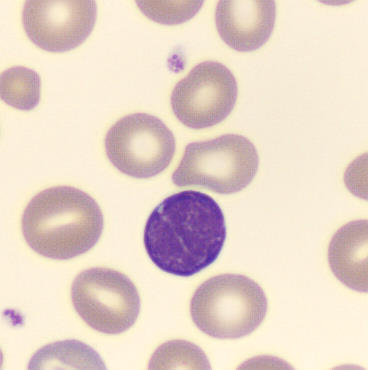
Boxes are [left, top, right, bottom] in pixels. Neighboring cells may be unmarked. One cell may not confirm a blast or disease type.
Microscope photo of a blood film.
Follicular lymphoma cell: [140, 187, 229, 277]